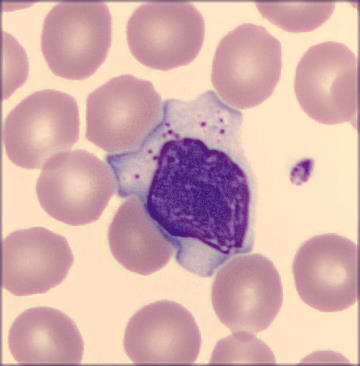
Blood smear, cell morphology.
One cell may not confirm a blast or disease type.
The cell is a large granular lymphocyte.